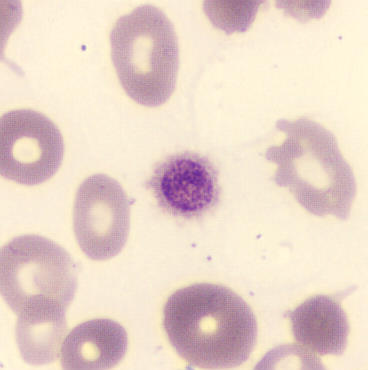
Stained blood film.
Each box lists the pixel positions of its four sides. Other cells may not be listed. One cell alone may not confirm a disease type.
left=147, top=151, right=223, bottom=223: giant platelet